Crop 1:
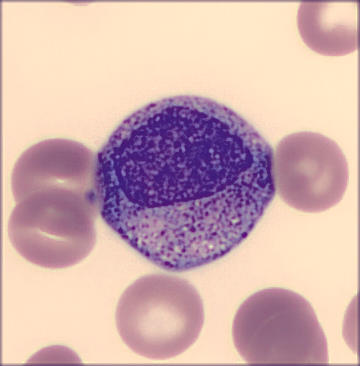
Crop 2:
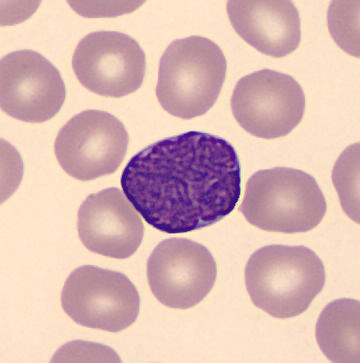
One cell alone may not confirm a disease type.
Cells from blood smears; they may come from different patients.
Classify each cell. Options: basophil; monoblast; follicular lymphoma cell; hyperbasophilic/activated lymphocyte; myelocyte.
Crop 1: myelocyte
Crop 2: follicular lymphoma cell